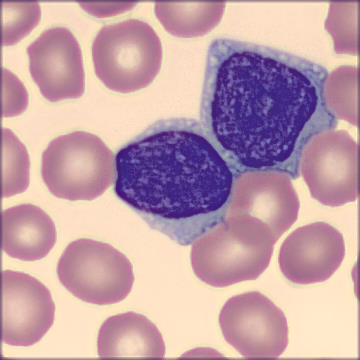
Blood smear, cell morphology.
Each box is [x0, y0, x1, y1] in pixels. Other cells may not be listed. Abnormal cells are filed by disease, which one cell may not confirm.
Chronic lymphocytic leukemia cell: [112, 115, 235, 246]
Chronic lymphocytic leukemia cell: [200, 36, 331, 177]